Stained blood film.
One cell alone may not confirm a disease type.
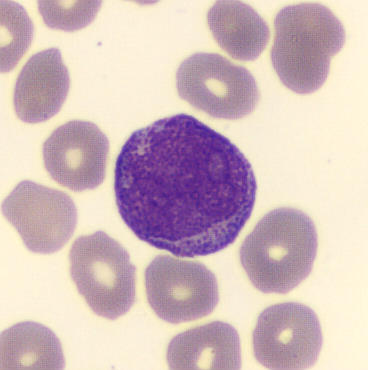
The cell is an acute promyelocytic leukemia (AML-M3) cell.